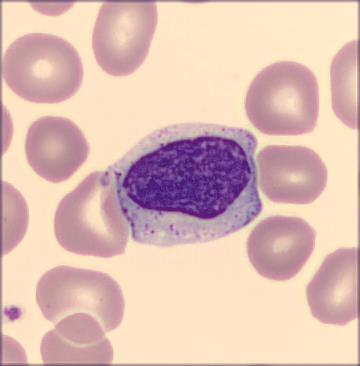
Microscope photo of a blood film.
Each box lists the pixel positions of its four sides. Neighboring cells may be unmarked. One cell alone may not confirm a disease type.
left=102, top=119, right=262, bottom=250: large granular lymphocyte